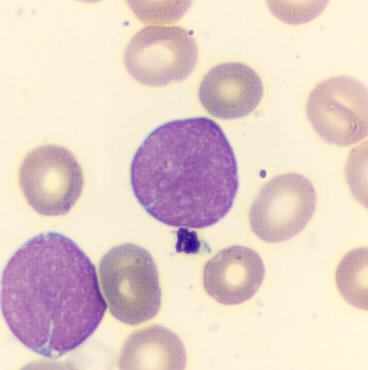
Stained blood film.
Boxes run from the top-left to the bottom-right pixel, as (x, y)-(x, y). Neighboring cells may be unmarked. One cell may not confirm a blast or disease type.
(2, 228)-(109, 362): lymphoblast
(128, 115)-(241, 229): lymphoblast